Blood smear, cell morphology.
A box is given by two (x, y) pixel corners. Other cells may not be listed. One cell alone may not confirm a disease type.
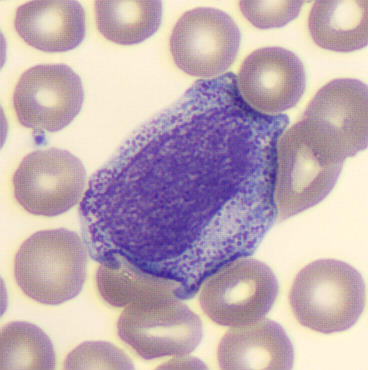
(74, 63)-(287, 296): promyelocyte